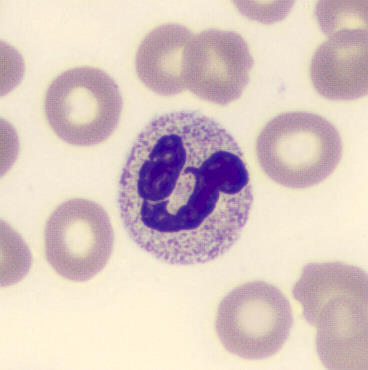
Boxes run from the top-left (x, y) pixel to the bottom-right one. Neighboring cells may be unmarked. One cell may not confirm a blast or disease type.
Blood smear, cell morphology.
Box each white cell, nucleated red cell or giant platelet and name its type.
Neutrophil: (115, 108) to (256, 268)